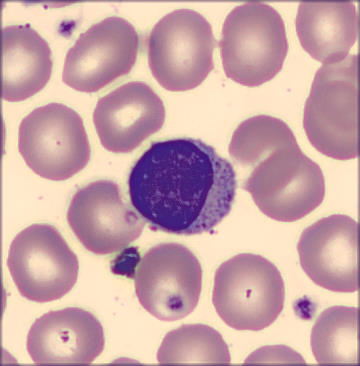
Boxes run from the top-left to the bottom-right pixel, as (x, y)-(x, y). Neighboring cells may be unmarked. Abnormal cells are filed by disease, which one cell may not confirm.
Peripheral blood smear.
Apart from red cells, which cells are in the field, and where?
Large granular lymphocyte: (126, 135)-(236, 237)